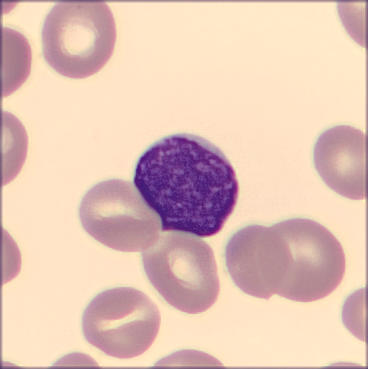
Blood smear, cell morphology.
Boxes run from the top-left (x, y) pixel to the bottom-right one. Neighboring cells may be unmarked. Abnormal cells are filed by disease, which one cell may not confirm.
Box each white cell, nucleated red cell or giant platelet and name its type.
Lymphoblast: (132, 131) to (240, 237)